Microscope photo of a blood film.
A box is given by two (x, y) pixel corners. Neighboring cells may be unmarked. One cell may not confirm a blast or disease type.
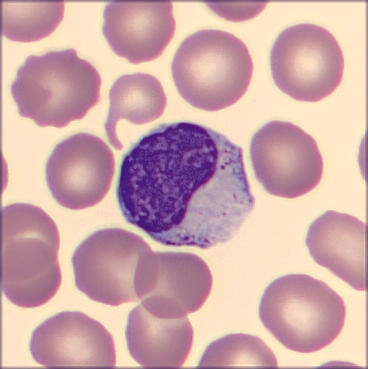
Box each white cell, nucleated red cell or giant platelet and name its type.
Large granular lymphocyte: (115, 119)-(254, 250)